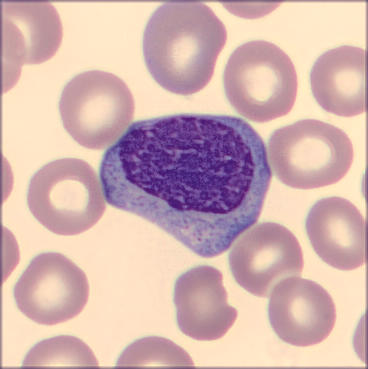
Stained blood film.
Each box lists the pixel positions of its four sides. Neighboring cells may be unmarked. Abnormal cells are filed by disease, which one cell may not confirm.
Hyperbasophilic/activated lymphocyte: left=97, top=109, right=273, bottom=257